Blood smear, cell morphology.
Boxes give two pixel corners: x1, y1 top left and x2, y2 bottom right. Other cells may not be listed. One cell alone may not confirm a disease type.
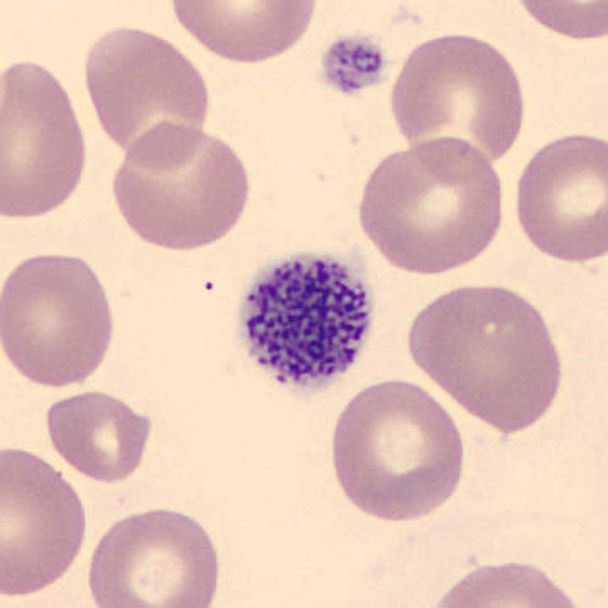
Giant platelet: x1=237 y1=251 x2=372 y2=392